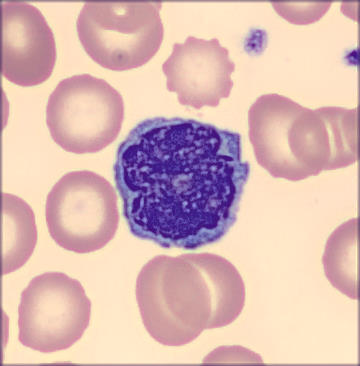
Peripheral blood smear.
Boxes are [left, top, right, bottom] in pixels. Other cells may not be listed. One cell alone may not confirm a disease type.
[111, 113, 250, 250]: follicular lymphoma cell